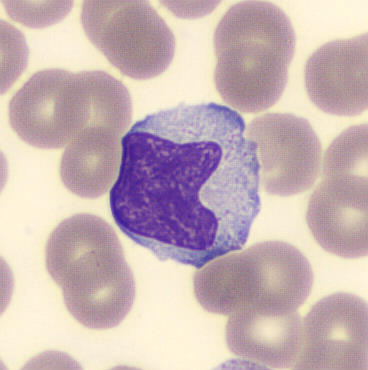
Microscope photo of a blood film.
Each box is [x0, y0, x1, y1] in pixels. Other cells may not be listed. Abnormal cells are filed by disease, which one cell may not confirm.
Hyperbasophilic/activated lymphocyte: [108, 99, 263, 268]